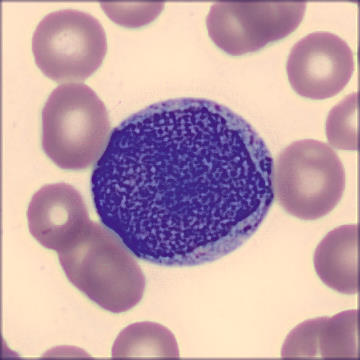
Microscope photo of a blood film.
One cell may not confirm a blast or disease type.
This is an acute promyelocytic leukemia (AML-M3) cell.